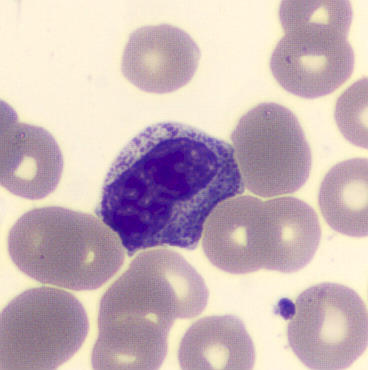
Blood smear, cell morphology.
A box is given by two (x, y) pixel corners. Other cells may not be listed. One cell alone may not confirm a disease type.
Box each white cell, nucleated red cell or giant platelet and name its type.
Metamyelocyte: (96, 118)-(244, 255)